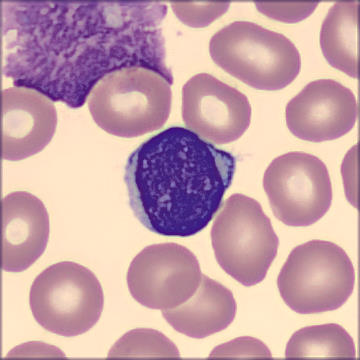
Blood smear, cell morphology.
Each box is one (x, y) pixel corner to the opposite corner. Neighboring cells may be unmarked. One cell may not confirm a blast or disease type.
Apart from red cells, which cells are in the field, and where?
Eosinophil: (0, 0) to (163, 90)
Chronic lymphocytic leukemia cell: (124, 125) to (236, 236)